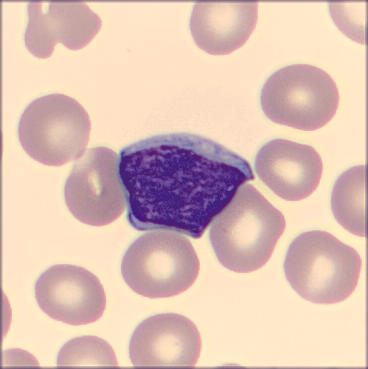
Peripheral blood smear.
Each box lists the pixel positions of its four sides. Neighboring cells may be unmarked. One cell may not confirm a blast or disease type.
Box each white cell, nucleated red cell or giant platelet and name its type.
Chronic lymphocytic leukemia cell: left=116, top=129, right=249, bottom=239